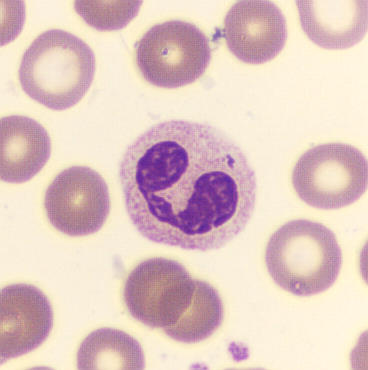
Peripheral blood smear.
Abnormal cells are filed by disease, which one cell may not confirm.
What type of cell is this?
This is a neutrophil.